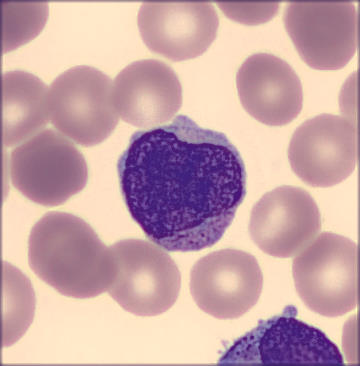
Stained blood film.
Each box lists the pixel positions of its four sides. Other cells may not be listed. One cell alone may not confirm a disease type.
Acute promyelocytic leukemia (AML-M3) cell: left=116, top=114, right=249, bottom=254